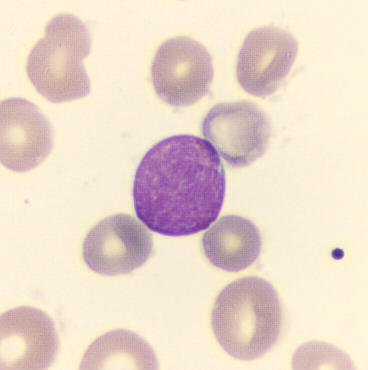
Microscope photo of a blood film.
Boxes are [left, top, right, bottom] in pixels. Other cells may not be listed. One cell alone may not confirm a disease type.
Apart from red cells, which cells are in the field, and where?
Lymphoblast: [130, 133, 227, 238]